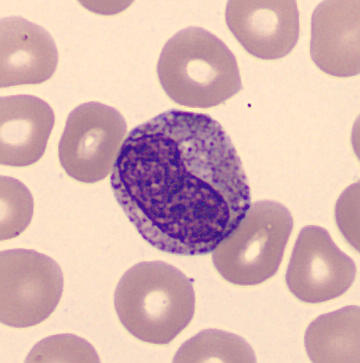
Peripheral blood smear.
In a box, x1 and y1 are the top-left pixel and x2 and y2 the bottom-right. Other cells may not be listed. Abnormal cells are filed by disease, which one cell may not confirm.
x1=109 y1=108 x2=251 y2=257: metamyelocyte